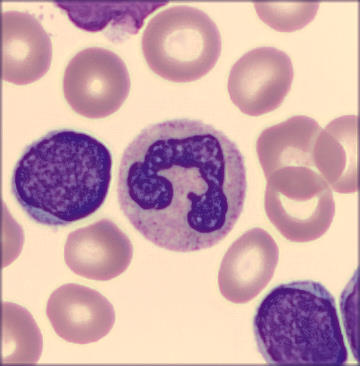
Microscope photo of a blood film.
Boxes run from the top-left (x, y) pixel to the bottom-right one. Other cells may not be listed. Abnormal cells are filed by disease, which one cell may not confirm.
(10, 127) to (111, 227): chronic lymphocytic leukemia cell
(123, 104) to (239, 251): neutrophil